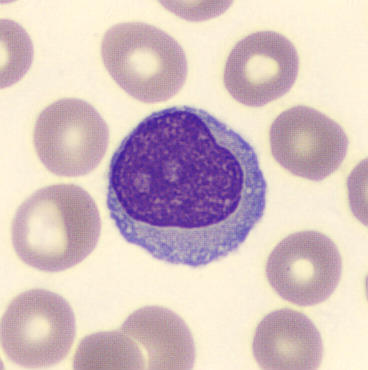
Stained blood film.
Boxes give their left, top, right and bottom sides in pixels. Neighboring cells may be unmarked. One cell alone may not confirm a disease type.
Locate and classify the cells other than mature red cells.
Undifferentiated blast: left=103, top=104, right=269, bottom=269